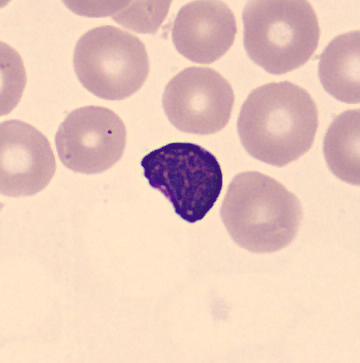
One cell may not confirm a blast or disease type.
Stained blood film.
Cell type: follicular lymphoma cell.